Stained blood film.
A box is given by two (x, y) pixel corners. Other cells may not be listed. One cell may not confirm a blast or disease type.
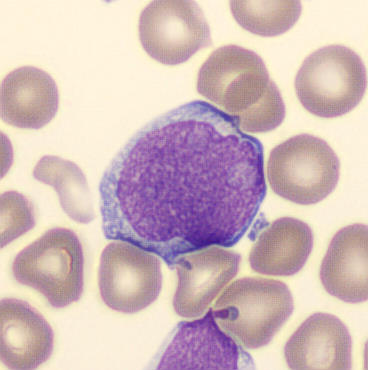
Monoblast: (96, 97)-(270, 268)